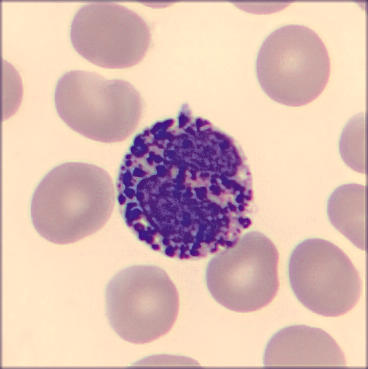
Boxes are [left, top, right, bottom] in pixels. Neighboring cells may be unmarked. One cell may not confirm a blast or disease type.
Blood smear, cell morphology.
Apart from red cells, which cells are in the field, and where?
Basophil: [114, 107, 255, 260]